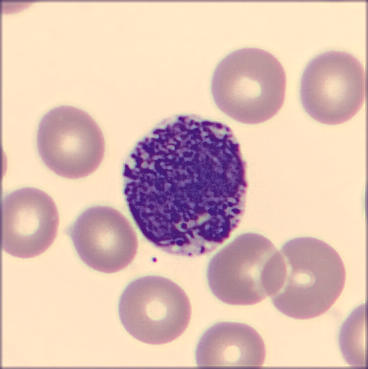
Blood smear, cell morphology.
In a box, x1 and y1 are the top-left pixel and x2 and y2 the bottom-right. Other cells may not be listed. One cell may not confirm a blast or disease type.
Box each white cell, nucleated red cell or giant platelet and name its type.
Basophil: x1=119 y1=112 x2=250 y2=259